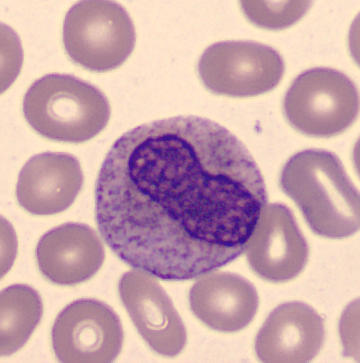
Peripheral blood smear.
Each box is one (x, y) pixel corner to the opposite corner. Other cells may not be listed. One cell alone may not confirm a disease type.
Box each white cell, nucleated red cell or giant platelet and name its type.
Metamyelocyte: (91, 112) to (267, 281)